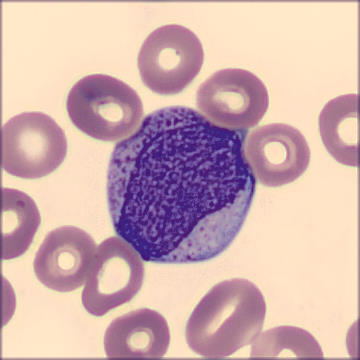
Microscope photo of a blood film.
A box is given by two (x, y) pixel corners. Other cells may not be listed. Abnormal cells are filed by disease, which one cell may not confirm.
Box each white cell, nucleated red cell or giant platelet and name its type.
Acute promyelocytic leukemia (AML-M3) cell: (103, 105)-(259, 265)